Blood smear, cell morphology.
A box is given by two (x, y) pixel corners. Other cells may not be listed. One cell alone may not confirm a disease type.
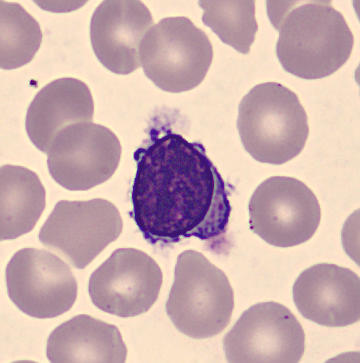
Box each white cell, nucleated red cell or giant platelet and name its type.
Lymphocyte: (127, 111)-(232, 255)